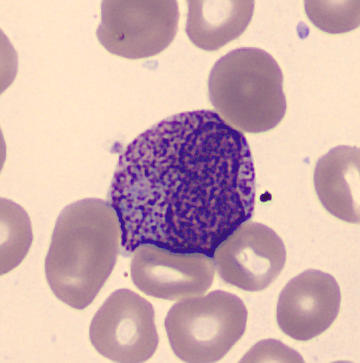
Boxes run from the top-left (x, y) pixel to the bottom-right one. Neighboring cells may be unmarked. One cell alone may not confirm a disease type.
Blood smear, cell morphology.
Promyelocyte: (106, 108) to (257, 264)